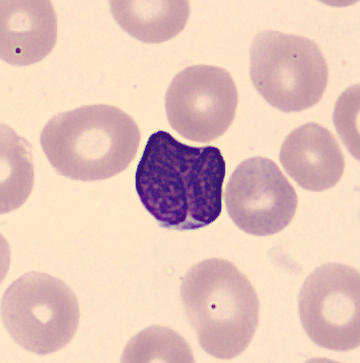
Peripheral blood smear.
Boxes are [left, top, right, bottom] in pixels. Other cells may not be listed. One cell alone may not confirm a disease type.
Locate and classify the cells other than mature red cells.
Follicular lymphoma cell: [133, 129, 224, 232]